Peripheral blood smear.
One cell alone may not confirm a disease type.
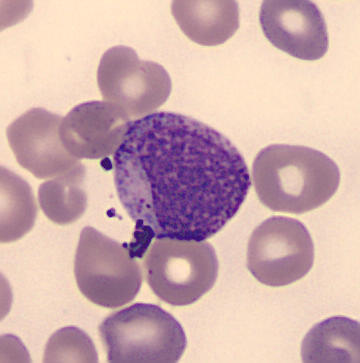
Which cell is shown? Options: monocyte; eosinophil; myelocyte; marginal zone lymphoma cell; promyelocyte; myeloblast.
The cell is a myelocyte.